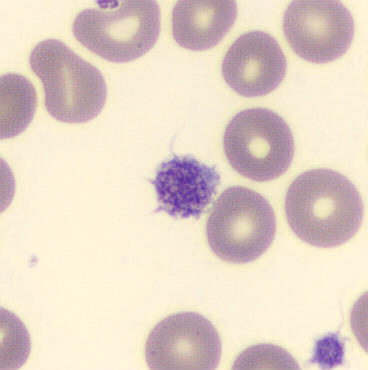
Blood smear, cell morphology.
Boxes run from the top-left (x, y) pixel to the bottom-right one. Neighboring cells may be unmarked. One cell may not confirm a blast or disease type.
Giant platelet: (138, 142) to (240, 229)